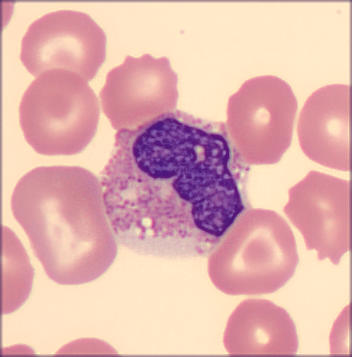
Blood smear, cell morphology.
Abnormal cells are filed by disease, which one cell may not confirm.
The cell is an eosinophil.